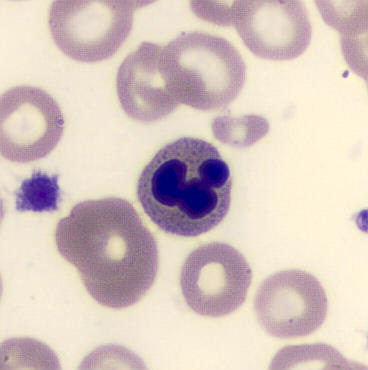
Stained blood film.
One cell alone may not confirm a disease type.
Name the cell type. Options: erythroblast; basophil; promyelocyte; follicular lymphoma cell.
The cell is an erythroblast.